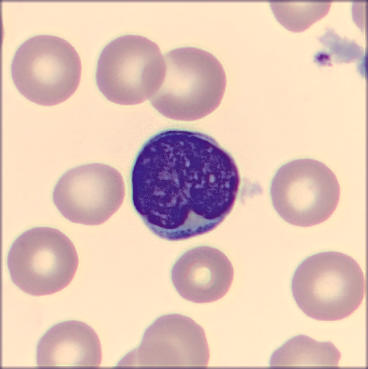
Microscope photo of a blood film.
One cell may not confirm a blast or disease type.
The cell is a chronic lymphocytic leukemia cell.